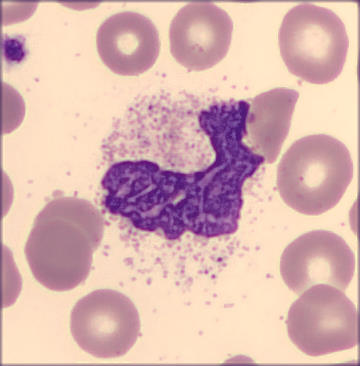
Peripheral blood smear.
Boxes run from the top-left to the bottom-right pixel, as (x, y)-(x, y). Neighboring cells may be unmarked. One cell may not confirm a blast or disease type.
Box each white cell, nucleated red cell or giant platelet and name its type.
Lysed cell: (97, 90)-(259, 242)